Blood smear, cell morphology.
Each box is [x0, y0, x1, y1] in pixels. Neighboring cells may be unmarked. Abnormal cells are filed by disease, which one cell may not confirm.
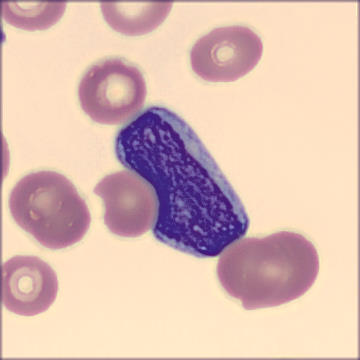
Undifferentiated blast: [113, 104, 250, 259]